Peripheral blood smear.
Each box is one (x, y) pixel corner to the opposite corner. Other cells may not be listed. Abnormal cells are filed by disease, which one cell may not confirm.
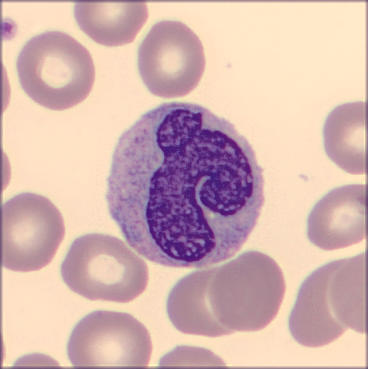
(104, 101) to (265, 270): monocyte